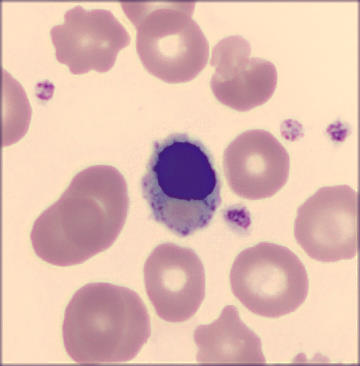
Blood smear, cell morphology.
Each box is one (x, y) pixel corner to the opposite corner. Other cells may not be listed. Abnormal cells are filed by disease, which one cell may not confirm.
(141, 132) to (220, 236): erythroblast